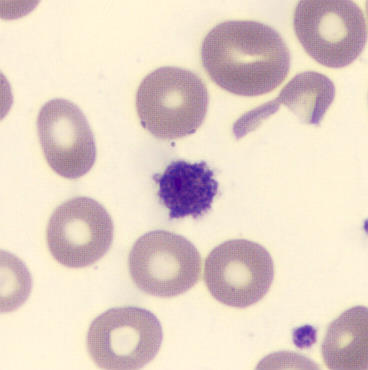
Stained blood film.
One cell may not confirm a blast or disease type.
Classified as a giant platelet.